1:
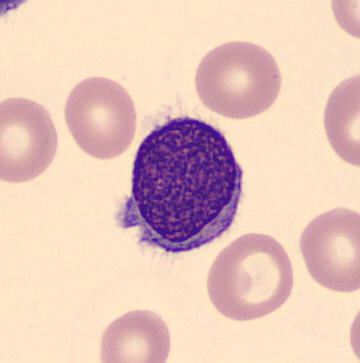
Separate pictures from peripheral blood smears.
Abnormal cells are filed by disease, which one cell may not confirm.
Marginal zone lymphoma cell.
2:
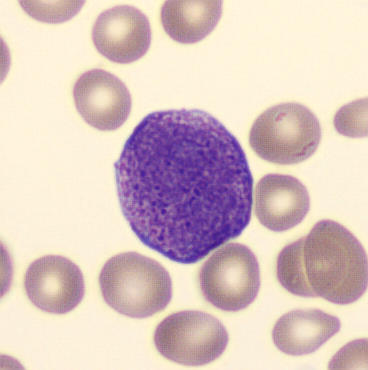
Acute promyelocytic leukemia (AML-M3) cell.